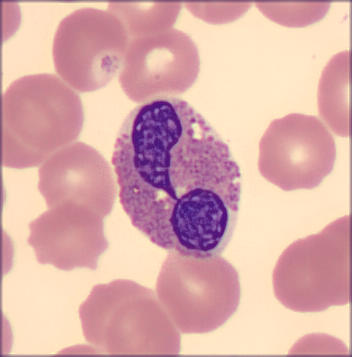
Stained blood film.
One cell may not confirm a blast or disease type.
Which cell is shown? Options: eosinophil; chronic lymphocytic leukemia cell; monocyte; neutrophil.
Eosinophil.